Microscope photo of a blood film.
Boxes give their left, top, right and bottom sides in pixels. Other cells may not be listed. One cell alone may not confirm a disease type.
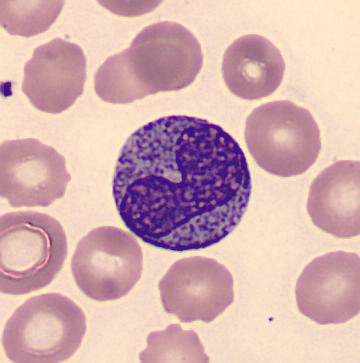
Metamyelocyte: left=110, top=113, right=254, bottom=255